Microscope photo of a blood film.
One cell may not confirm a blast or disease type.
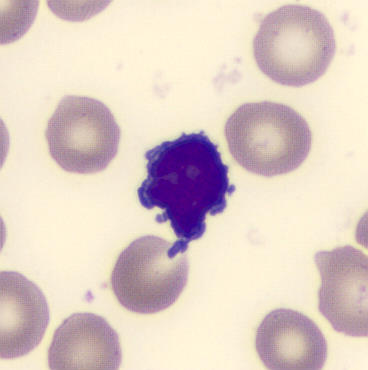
Lymphocyte.